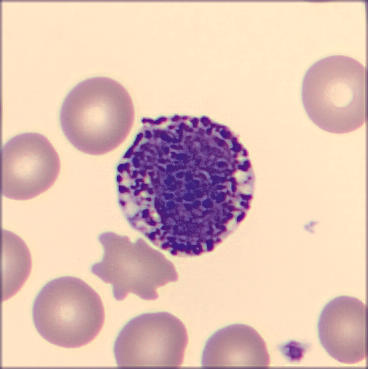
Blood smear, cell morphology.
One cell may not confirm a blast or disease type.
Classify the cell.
This is a basophil.